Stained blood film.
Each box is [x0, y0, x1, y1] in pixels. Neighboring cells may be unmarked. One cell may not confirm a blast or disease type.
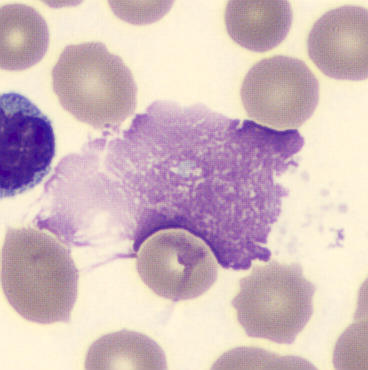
Lysed cell: [113, 101, 302, 275]